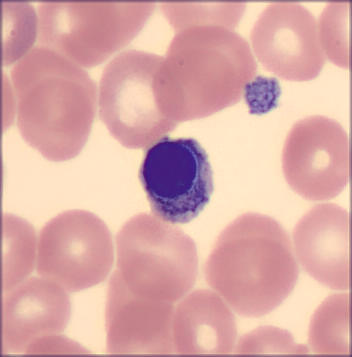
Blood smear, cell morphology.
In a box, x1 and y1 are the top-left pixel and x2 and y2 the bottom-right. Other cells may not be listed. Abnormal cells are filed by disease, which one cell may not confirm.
Erythroblast: x1=139 y1=133 x2=216 y2=223